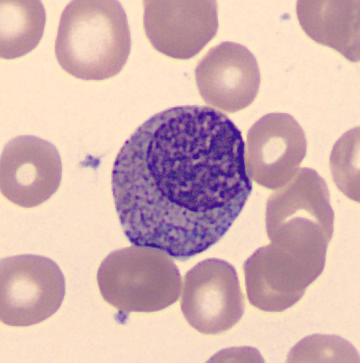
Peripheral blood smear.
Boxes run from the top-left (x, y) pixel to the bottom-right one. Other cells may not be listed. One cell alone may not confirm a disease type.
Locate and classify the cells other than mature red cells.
Myelocyte: (109, 104) to (254, 260)